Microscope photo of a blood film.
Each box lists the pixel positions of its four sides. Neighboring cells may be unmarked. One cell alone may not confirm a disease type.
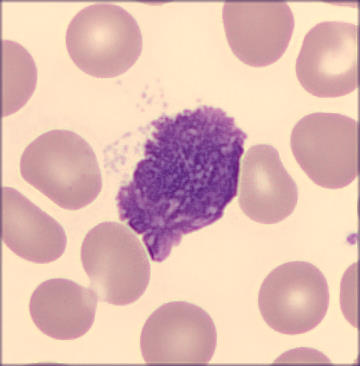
left=115, top=104, right=248, bottom=263: lysed cell